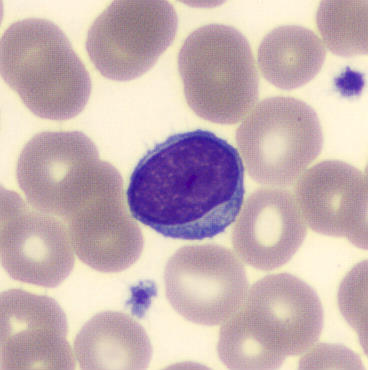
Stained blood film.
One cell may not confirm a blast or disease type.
The cell is a hyperbasophilic/activated lymphocyte.